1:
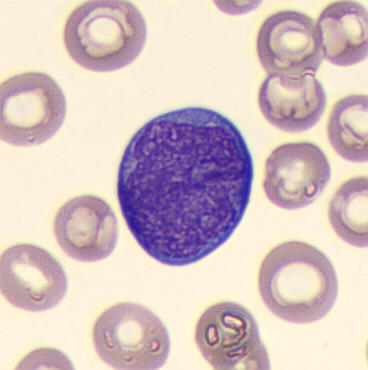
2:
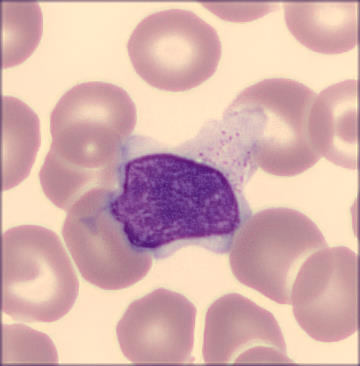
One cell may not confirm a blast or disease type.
Separate pictures from peripheral blood smears.
1: acute promyelocytic leukemia (AML-M3) cell
2: large granular lymphocyte